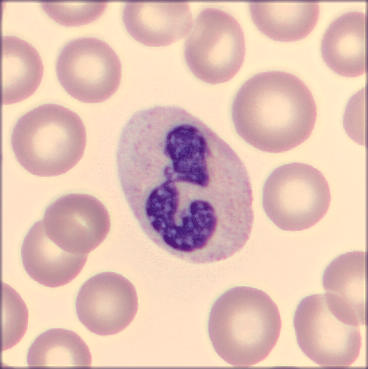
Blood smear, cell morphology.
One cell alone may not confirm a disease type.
Neutrophil.